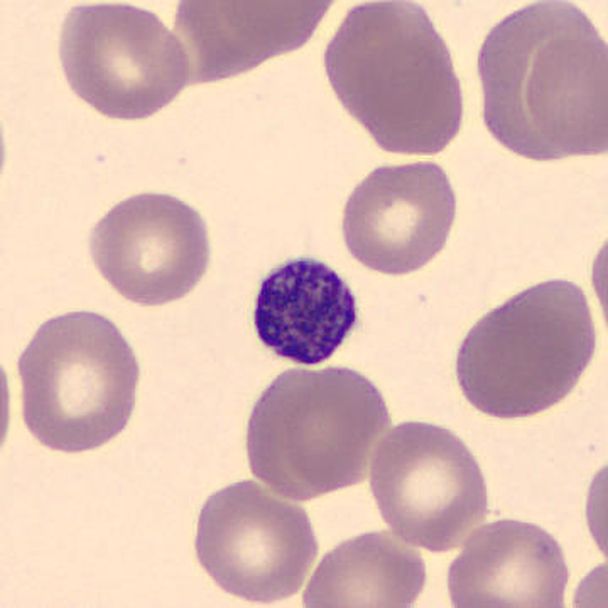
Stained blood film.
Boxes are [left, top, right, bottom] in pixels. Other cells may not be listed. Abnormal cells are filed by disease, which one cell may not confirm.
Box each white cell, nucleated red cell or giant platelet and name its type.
Giant platelet: [250, 255, 359, 364]